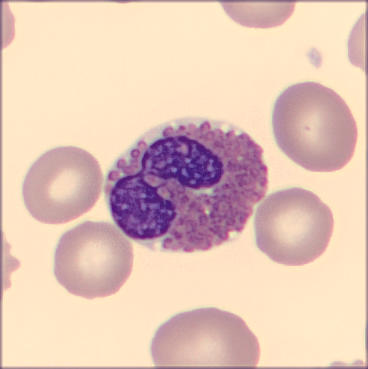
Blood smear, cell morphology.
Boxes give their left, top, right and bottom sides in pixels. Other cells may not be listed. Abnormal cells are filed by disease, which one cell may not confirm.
left=103, top=116, right=268, bottom=256: eosinophil